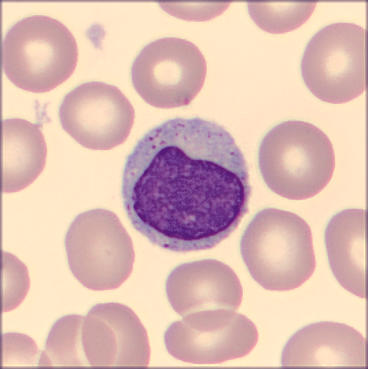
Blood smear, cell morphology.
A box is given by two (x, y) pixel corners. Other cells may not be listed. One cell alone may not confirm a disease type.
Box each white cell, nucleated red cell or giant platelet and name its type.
Large granular lymphocyte: (120, 115)-(252, 256)